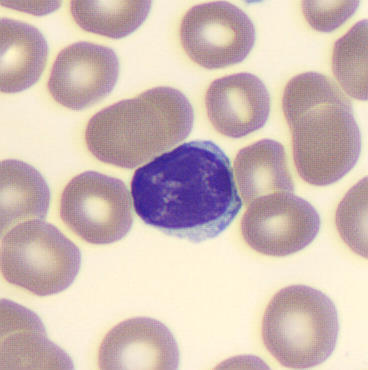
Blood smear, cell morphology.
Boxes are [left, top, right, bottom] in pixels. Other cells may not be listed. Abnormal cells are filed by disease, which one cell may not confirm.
Chronic lymphocytic leukemia cell: [128, 137, 242, 244]